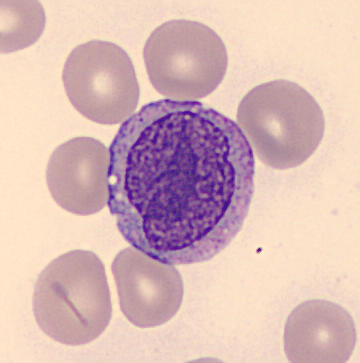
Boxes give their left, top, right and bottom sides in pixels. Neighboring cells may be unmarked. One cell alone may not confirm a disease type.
Peripheral blood smear.
left=105, top=98, right=255, bottom=266: monoblast